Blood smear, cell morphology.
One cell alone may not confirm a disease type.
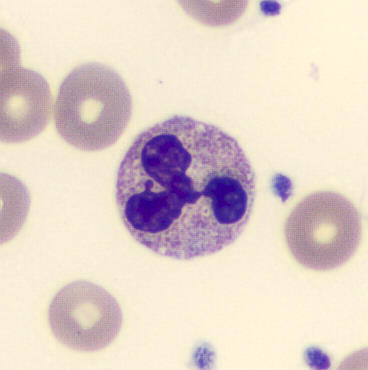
This is a neutrophil.